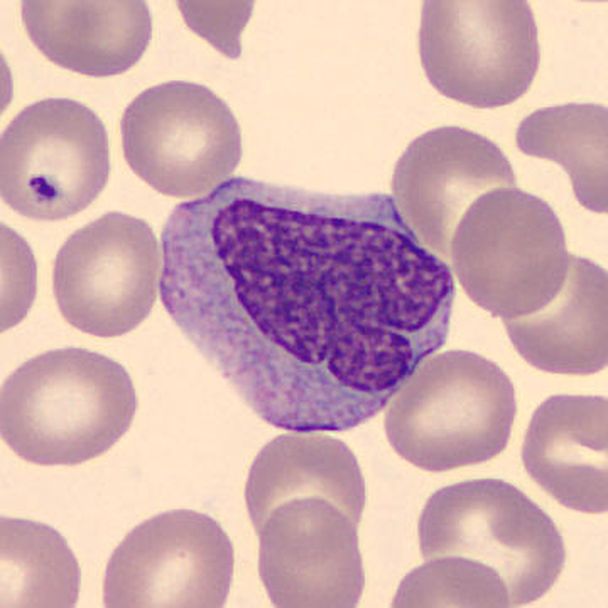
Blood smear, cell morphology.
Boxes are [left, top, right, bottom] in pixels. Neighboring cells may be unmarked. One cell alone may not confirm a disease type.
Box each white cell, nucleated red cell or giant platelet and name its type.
Monocyte: [157, 169, 455, 433]